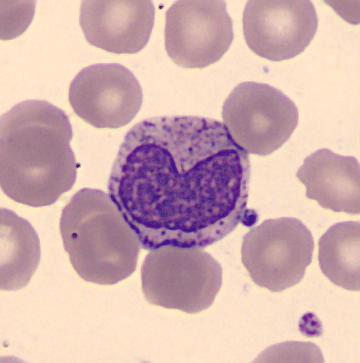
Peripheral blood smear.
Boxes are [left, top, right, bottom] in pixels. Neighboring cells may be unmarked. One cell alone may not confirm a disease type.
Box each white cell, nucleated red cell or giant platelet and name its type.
Metamyelocyte: [105, 112, 251, 252]